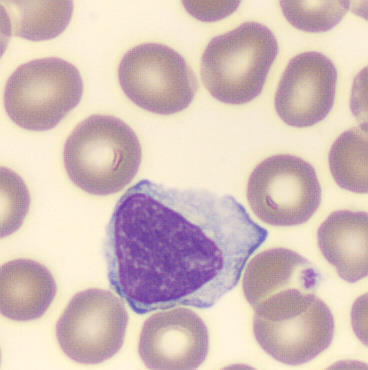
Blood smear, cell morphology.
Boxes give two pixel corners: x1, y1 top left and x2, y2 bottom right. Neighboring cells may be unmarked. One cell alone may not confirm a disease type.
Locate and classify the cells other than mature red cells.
Hyperbasophilic/activated lymphocyte: x1=101 y1=176 x2=263 y2=315